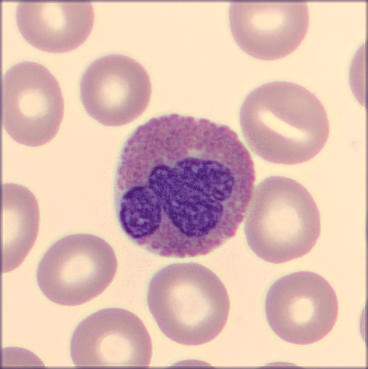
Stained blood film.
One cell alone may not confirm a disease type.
The cell is an eosinophil.